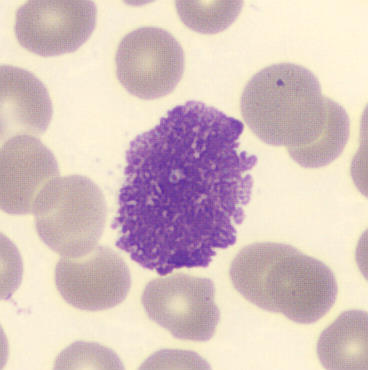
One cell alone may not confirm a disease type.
Microscope photo of a blood film.
The cell is a lysed cell.